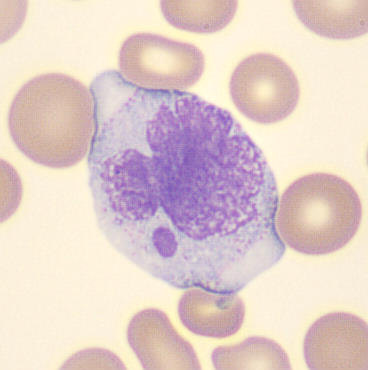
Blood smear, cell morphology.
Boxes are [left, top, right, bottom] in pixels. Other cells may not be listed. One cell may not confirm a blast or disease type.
Monocyte: [83, 82, 286, 297]